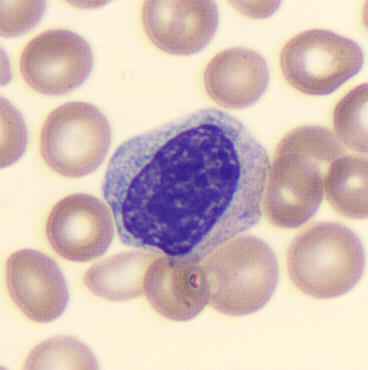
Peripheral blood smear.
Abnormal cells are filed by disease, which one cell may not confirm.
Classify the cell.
The cell is a myelocyte.